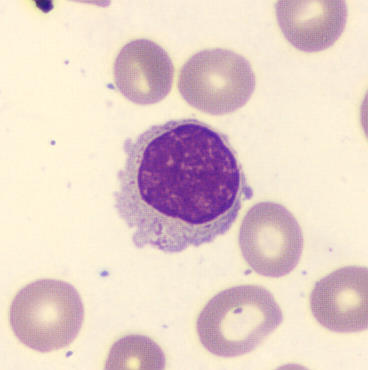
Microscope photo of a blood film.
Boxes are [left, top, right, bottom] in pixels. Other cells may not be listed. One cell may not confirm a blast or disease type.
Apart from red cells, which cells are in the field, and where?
Lymphocyte: [113, 117, 247, 255]